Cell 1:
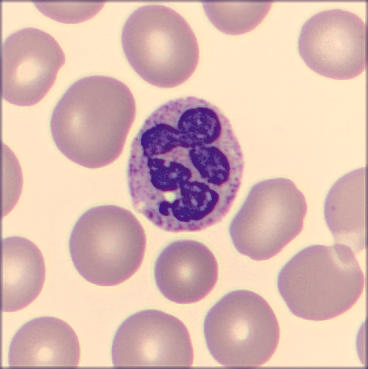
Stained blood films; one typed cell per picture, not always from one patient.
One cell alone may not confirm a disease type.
Neutrophil.
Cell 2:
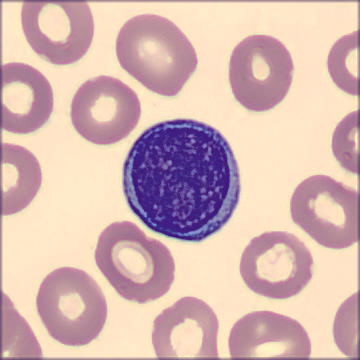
Mantle cell lymphoma cell.
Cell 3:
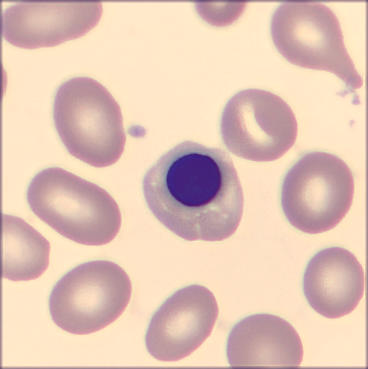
Erythroblast.
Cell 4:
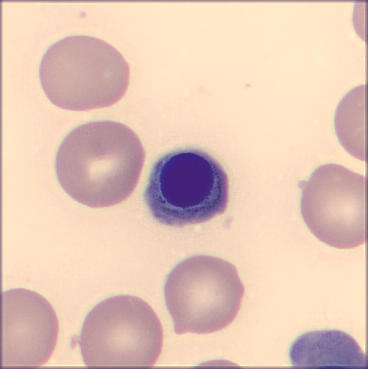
Erythroblast.